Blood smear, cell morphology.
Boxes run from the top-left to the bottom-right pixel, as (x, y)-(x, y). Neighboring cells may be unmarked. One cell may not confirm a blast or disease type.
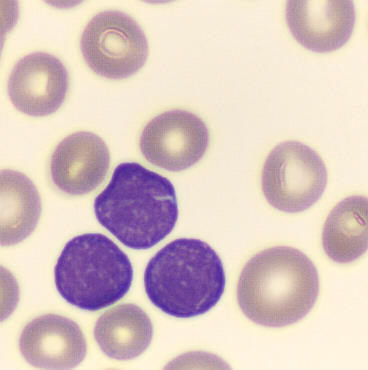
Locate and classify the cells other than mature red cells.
3 cells are marked: follicular lymphoma cell (3).
Follicular lymphoma cell: (21, 232)-(137, 317)
Follicular lymphoma cell: (93, 161)-(180, 250)
Follicular lymphoma cell: (141, 235)-(228, 318)